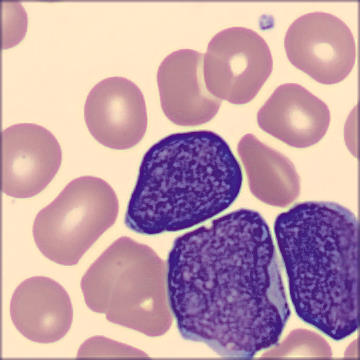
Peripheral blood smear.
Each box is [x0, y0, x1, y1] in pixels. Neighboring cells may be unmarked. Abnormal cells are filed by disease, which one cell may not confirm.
Undifferentiated blast: [124, 129, 243, 235]
Undifferentiated blast: [165, 208, 287, 358]
Undifferentiated blast: [273, 199, 360, 340]
3 cells are marked: undifferentiated blast (3).